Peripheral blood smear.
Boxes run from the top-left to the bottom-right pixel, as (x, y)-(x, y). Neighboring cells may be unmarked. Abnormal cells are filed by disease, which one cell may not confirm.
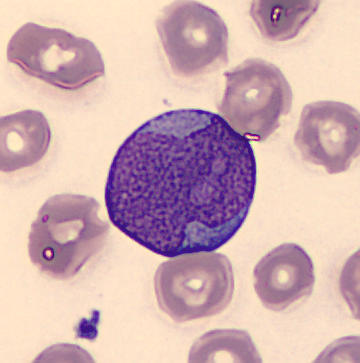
(102, 107)-(259, 257): myeloblast